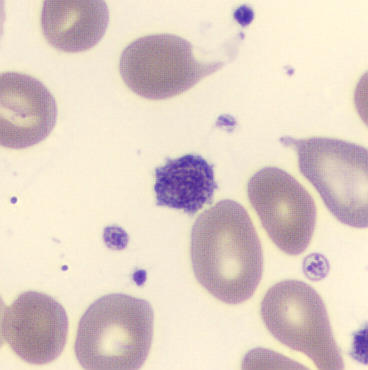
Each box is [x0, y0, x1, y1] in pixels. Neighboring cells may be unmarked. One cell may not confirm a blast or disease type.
Peripheral blood smear.
Giant platelet: [152, 152, 217, 214]
Giant platelet: [347, 311, 368, 366]